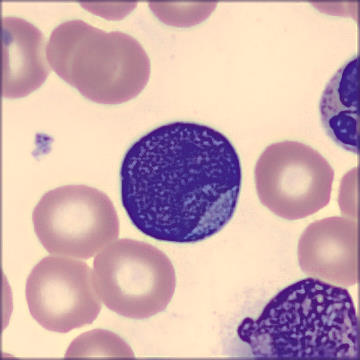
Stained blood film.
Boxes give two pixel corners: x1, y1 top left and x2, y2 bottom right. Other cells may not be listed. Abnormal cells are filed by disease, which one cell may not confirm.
Undifferentiated blast: x1=118 y1=118 x2=245 y2=246